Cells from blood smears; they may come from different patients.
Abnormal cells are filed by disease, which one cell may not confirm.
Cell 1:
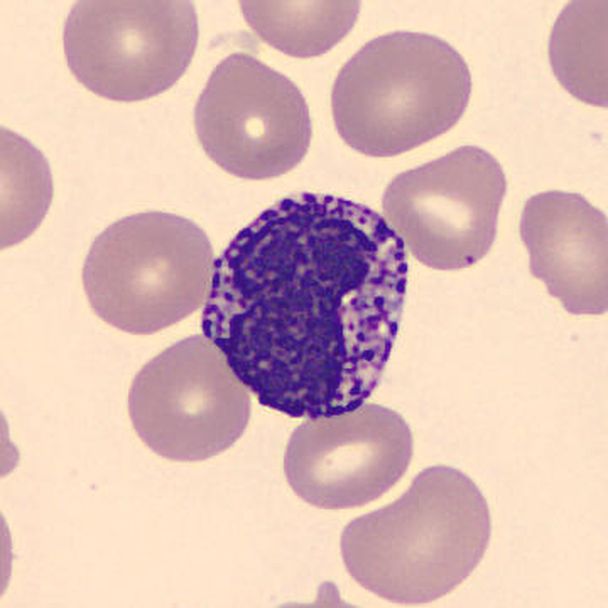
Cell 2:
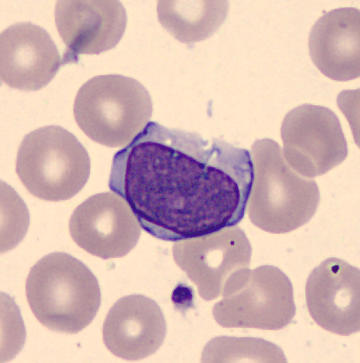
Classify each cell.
Cell 1: basophil
Cell 2: hyperbasophilic/activated lymphocyte